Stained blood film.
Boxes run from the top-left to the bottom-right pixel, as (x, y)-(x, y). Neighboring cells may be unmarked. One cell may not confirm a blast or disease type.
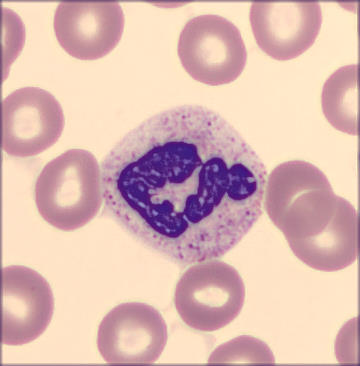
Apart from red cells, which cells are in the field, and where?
Neutrophil: (98, 104)-(267, 266)